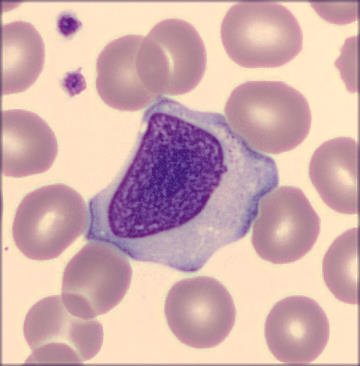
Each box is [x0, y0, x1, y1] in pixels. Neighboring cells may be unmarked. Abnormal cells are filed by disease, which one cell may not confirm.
Microscope photo of a blood film.
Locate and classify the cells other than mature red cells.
Hyperbasophilic/activated lymphocyte: [83, 97, 278, 274]